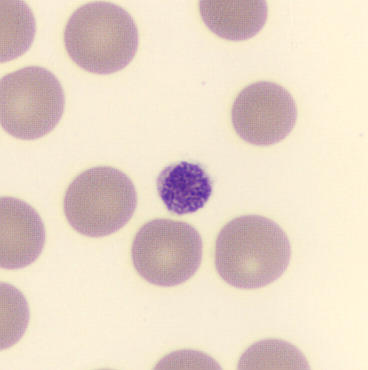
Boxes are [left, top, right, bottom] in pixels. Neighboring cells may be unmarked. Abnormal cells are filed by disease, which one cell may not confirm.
Blood smear, cell morphology.
Giant platelet: [154, 159, 213, 215]